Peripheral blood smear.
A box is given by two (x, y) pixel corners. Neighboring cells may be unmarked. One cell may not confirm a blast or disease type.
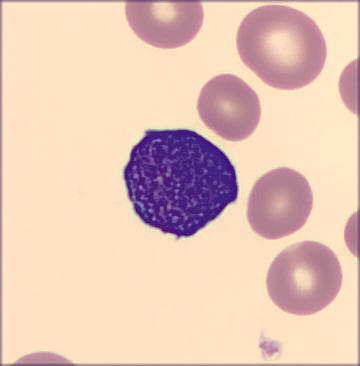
Lymphoblast: (122, 126)-(239, 238)